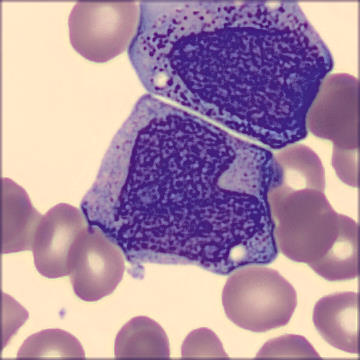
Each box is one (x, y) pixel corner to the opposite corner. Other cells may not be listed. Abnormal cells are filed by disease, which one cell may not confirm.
Peripheral blood smear.
(80, 94) to (286, 276): acute promyelocytic leukemia (AML-M3) cell
(132, 0) to (321, 130): acute promyelocytic leukemia (AML-M3) cell